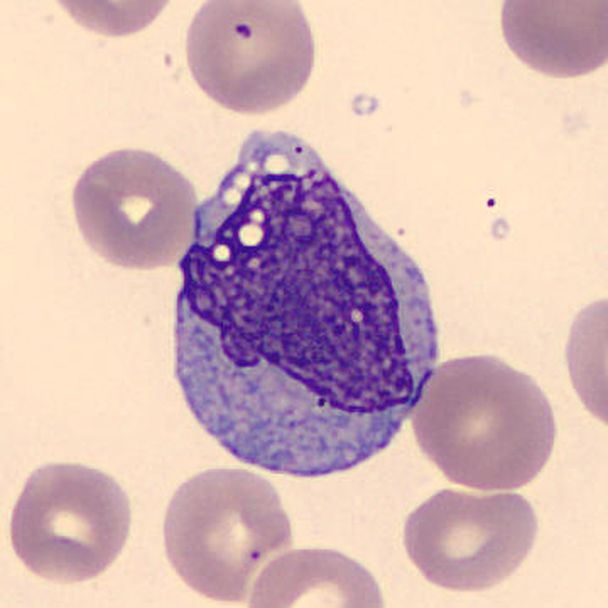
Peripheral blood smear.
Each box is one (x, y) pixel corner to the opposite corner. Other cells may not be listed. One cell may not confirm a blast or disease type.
Monocyte: (172, 132) to (440, 482)